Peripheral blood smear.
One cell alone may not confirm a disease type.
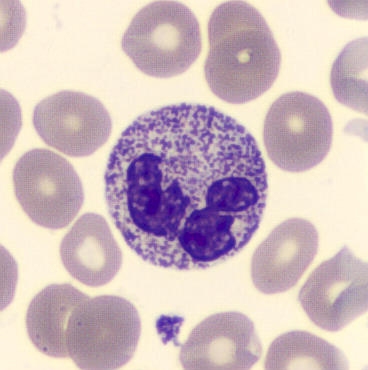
The cell is a neutrophil.